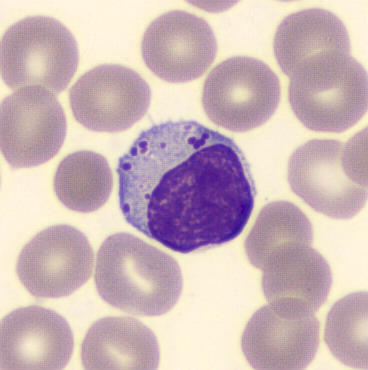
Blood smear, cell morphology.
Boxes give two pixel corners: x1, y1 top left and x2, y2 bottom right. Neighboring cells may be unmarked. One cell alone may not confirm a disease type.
Large granular lymphocyte: x1=115 y1=117 x2=258 y2=256